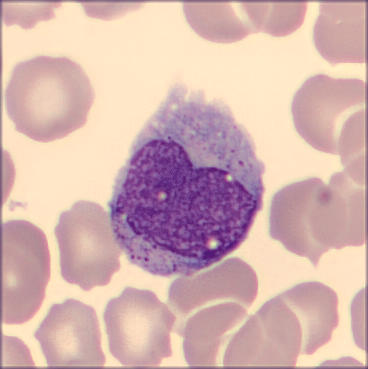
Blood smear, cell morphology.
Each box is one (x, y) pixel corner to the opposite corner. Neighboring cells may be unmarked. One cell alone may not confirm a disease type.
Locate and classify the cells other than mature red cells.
Monocyte: (106, 94) to (265, 277)